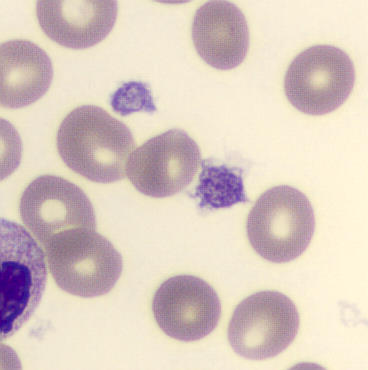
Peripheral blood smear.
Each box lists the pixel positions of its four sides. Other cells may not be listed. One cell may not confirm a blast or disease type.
left=190, top=130, right=240, bottom=256: giant platelet